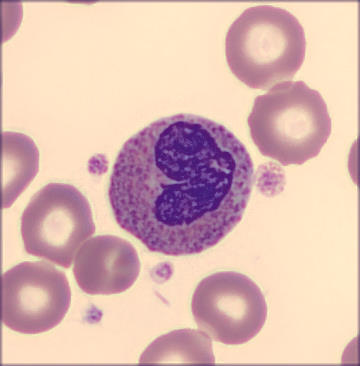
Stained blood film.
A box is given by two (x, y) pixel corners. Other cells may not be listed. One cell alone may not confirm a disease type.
Eosinophil: (106, 112)-(254, 258)